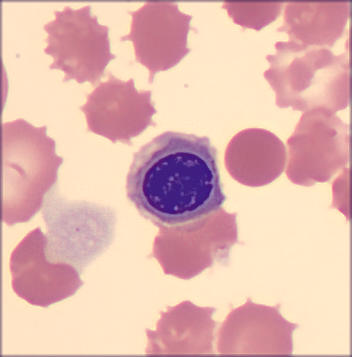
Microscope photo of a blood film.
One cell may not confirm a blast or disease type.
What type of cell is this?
Erythroblast.